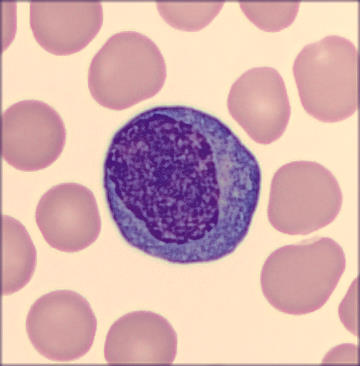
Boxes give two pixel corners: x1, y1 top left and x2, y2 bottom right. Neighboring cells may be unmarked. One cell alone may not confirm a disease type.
Stained blood film.
Hyperbasophilic/activated lymphocyte: x1=99 y1=103 x2=262 y2=265